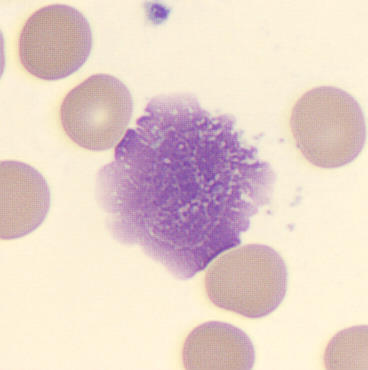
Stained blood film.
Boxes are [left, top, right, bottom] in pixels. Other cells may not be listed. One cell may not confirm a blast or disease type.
Lysed cell: [95, 91, 274, 281]